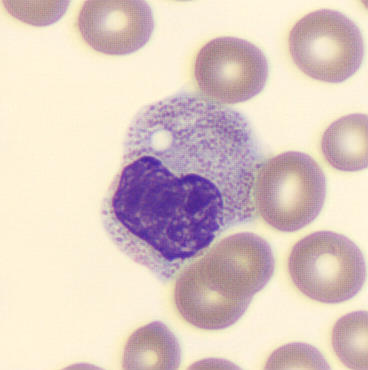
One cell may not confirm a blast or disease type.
Blood smear, cell morphology.
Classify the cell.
This is a metamyelocyte.